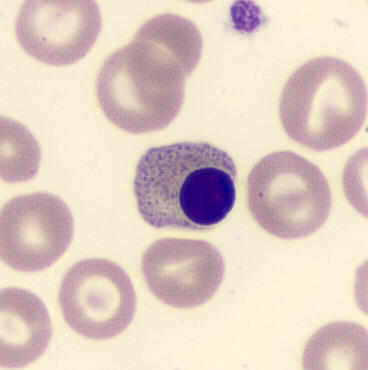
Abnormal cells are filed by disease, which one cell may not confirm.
Stained blood film.
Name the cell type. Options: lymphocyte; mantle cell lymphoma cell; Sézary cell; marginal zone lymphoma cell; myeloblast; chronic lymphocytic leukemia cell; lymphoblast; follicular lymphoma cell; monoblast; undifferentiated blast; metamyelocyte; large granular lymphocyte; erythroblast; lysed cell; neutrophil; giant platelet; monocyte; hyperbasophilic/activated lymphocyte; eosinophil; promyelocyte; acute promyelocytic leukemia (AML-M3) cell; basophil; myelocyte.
Erythroblast.